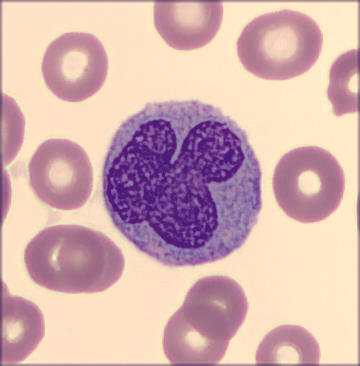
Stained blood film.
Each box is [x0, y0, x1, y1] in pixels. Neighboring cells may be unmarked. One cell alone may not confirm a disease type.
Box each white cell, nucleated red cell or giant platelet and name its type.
Monocyte: [98, 98, 264, 269]